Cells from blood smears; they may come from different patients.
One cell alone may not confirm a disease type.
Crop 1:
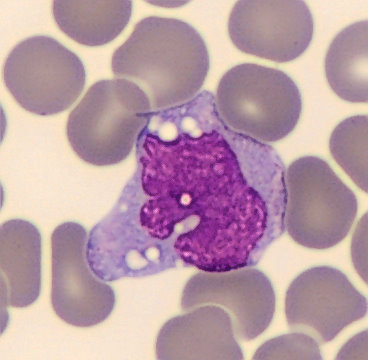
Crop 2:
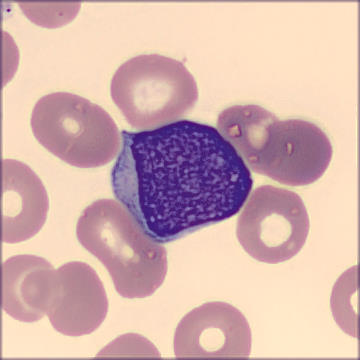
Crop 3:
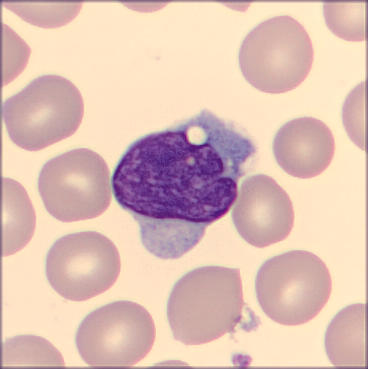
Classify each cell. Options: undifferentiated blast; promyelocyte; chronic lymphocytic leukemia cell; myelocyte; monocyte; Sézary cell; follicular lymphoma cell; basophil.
Crop 1: monocyte
Crop 2: undifferentiated blast
Crop 3: chronic lymphocytic leukemia cell